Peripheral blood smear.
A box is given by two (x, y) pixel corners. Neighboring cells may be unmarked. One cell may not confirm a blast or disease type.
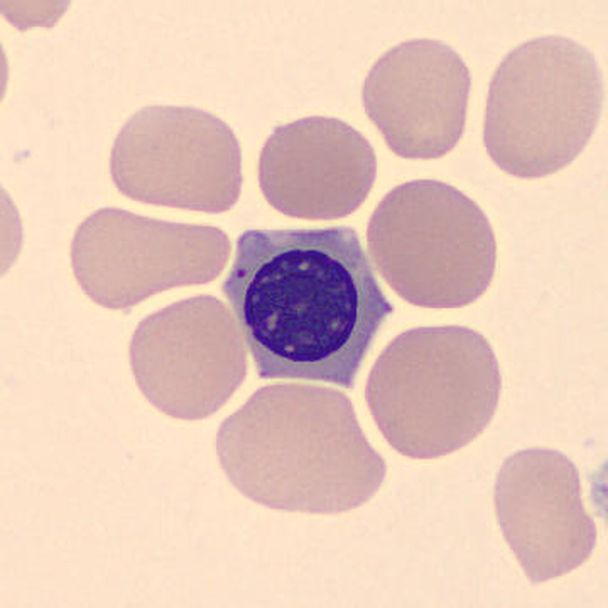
Erythroblast: (227, 222)-(388, 388)